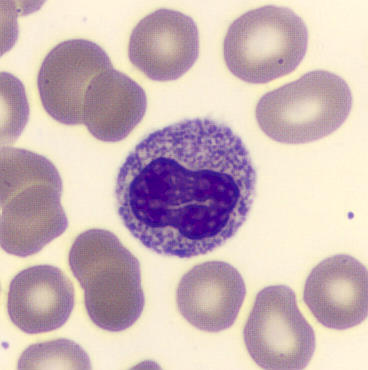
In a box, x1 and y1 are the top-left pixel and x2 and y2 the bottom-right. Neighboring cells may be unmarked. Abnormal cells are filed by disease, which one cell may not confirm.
Blood smear, cell morphology.
Neutrophil: x1=113 y1=115 x2=260 y2=262